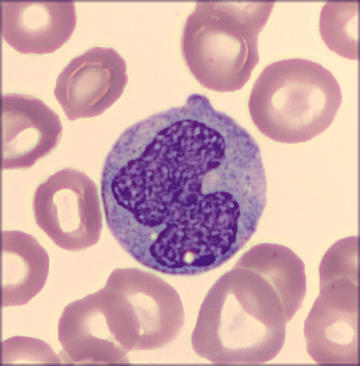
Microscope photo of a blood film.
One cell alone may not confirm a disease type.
Classified as a monocyte.